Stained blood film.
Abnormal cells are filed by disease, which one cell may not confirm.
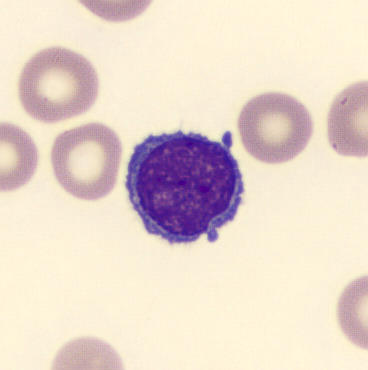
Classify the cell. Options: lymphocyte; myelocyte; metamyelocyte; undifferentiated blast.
Lymphocyte.